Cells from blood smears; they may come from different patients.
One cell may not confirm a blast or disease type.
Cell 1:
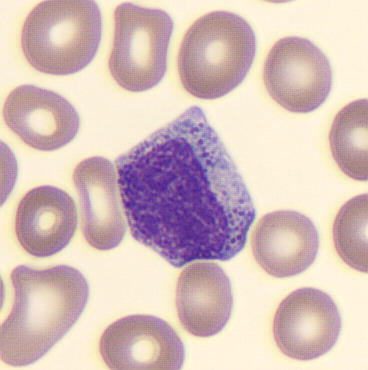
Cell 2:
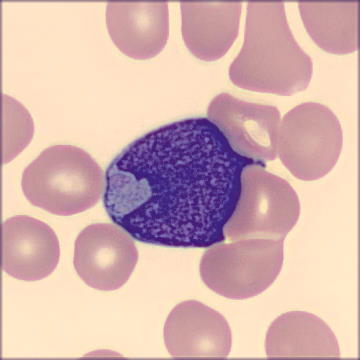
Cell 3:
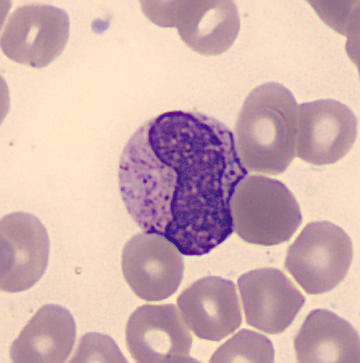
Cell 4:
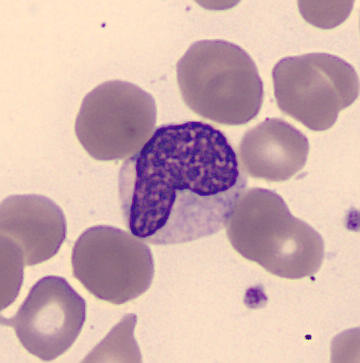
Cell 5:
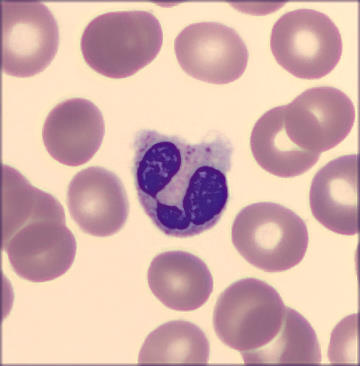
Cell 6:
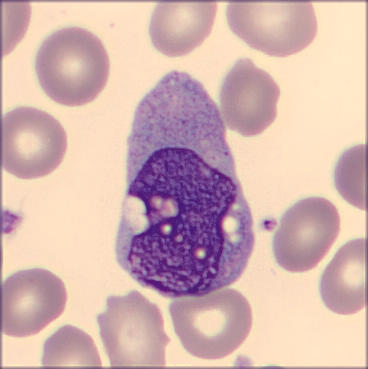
Cell 1: myelocyte
Cell 2: undifferentiated blast
Cell 3: metamyelocyte
Cell 4: metamyelocyte
Cell 5: neutrophil
Cell 6: monocyte